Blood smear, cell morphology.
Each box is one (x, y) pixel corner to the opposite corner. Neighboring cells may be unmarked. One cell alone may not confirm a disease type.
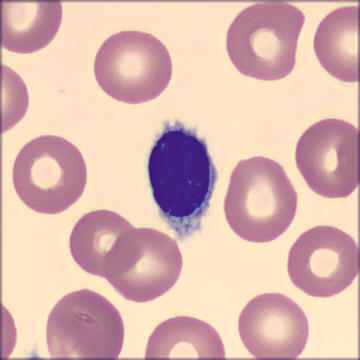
Chronic lymphocytic leukemia cell: (146, 121) to (218, 240)